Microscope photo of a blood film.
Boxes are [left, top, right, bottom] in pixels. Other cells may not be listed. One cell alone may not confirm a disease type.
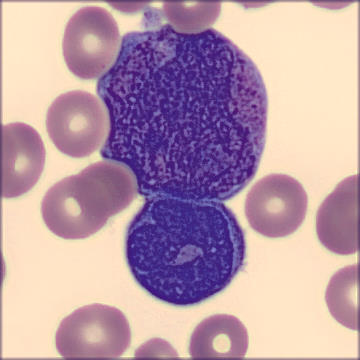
Acute promyelocytic leukemia (AML-M3) cell: [95, 16, 267, 207]
Monocyte: [101, 197, 245, 289]